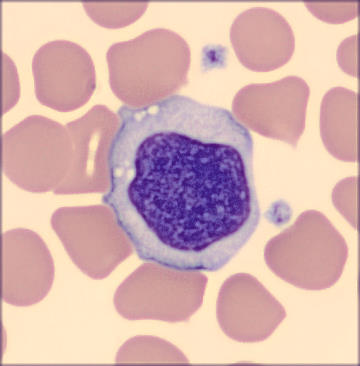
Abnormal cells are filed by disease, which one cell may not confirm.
Microscope photo of a blood film.
Marginal zone lymphoma cell.